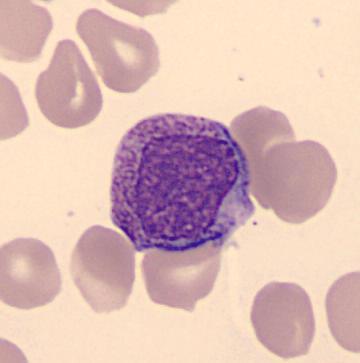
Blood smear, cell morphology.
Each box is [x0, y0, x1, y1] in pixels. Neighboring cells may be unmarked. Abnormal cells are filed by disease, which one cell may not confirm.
[106, 111, 254, 263]: myelocyte